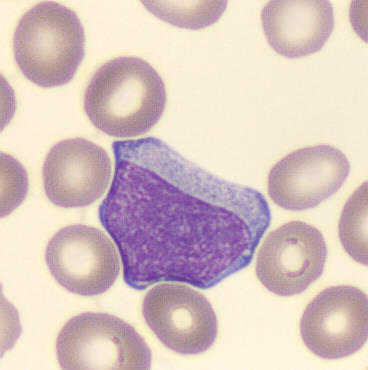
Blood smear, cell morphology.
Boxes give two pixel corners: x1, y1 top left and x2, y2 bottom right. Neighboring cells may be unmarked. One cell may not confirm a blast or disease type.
Undifferentiated blast: x1=95 y1=133 x2=272 y2=297